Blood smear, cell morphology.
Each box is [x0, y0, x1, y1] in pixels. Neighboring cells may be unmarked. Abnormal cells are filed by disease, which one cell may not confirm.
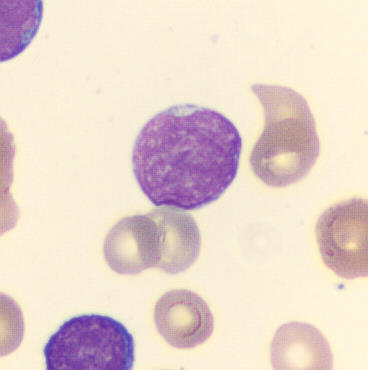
Lymphoblast: [129, 99, 244, 212]